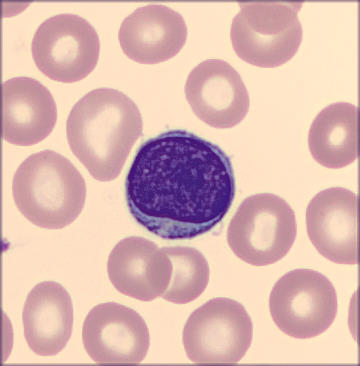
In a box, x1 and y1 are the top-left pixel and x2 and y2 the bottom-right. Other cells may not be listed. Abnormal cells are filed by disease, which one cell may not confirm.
Microscope photo of a blood film.
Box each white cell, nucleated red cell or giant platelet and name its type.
Lymphocyte: x1=124 y1=127 x2=236 y2=240